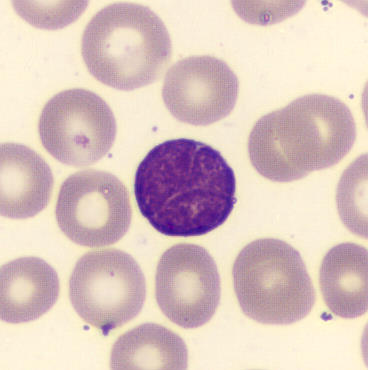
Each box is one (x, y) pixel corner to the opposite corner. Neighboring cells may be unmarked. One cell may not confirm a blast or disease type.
Microscope photo of a blood film.
(132, 135) to (239, 240): mantle cell lymphoma cell